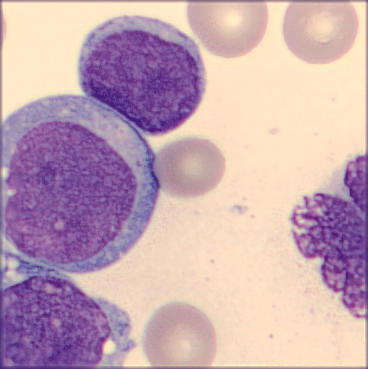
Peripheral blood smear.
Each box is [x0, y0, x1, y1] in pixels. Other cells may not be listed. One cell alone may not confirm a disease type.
Monoblast: [2, 92, 159, 277]
Lymphocyte: [66, 19, 226, 132]
Lysed cell: [270, 144, 368, 320]
3 cells are marked: monoblast (1), lymphocyte (1) and lysed cell (1).